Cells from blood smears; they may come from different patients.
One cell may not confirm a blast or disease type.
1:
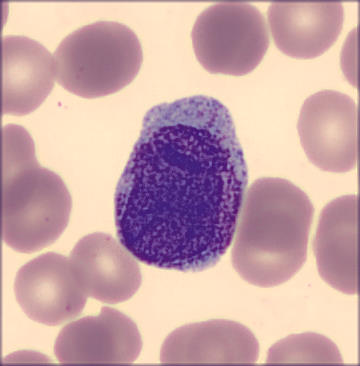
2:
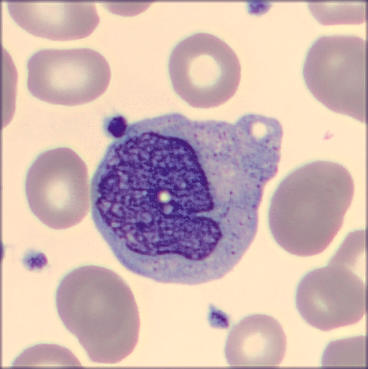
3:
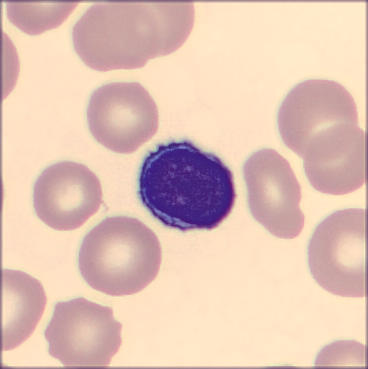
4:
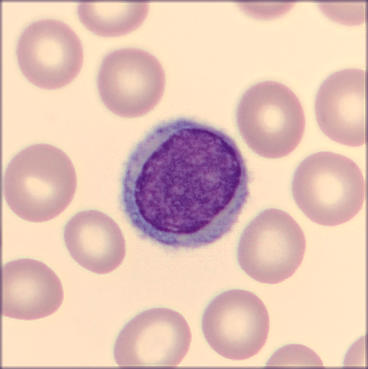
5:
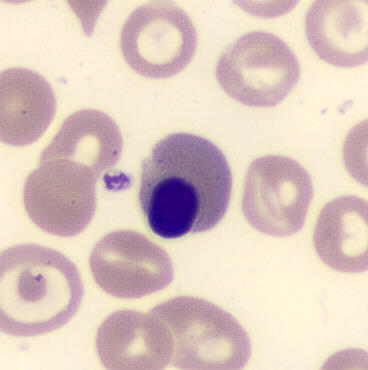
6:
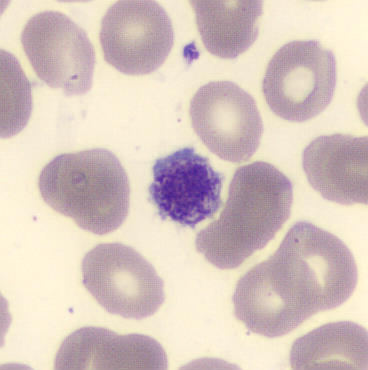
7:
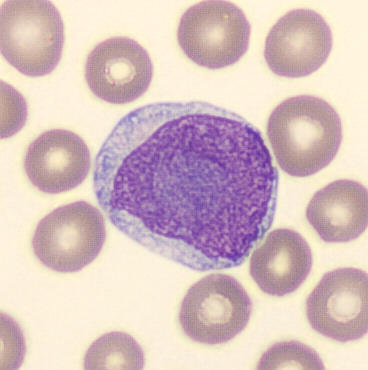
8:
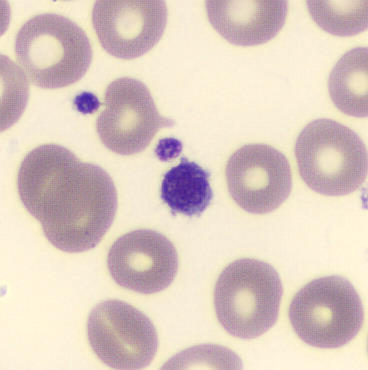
1: acute promyelocytic leukemia (AML-M3) cell
2: monocyte
3: chronic lymphocytic leukemia cell
4: marginal zone lymphoma cell
5: erythroblast
6: giant platelet
7: monoblast
8: giant platelet